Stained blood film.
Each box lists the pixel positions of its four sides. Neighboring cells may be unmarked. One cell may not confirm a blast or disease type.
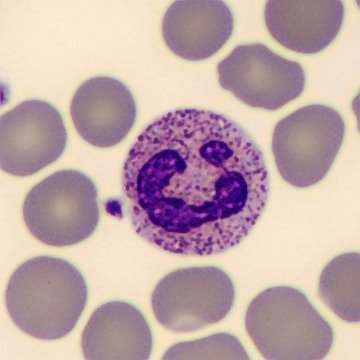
Neutrophil: left=119, top=105, right=271, bottom=259